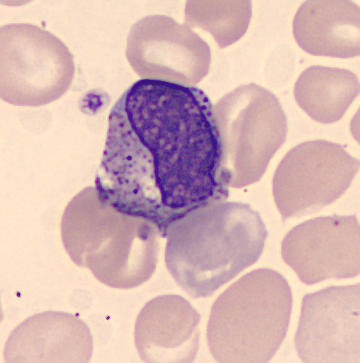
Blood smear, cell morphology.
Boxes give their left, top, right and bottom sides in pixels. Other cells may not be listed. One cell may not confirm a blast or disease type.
Metamyelocyte: left=99, top=76, right=227, bottom=236